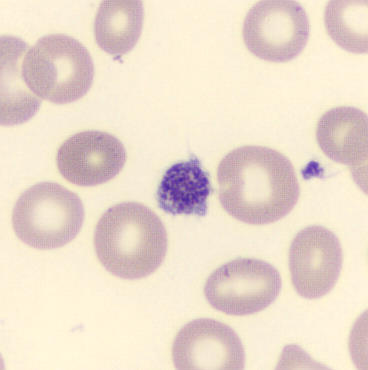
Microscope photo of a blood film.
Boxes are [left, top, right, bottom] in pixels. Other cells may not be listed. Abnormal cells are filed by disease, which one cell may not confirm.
Giant platelet: [152, 155, 213, 219]